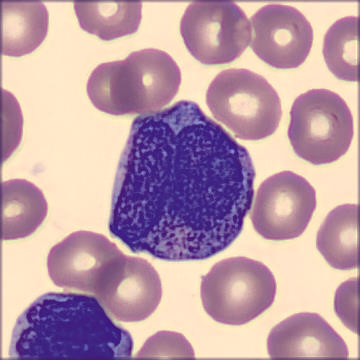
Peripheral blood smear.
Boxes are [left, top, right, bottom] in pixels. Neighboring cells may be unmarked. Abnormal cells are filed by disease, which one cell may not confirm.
[107, 100, 257, 263]: acute promyelocytic leukemia (AML-M3) cell